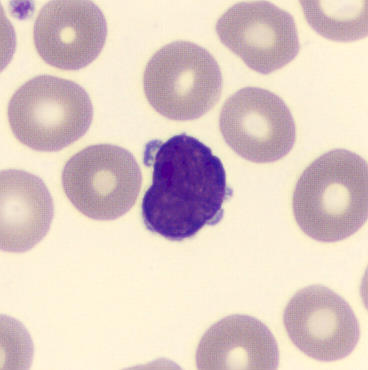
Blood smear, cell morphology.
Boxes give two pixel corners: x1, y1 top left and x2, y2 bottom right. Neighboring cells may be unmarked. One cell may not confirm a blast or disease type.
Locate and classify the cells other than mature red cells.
Sézary cell: x1=140 y1=131 x2=229 y2=241